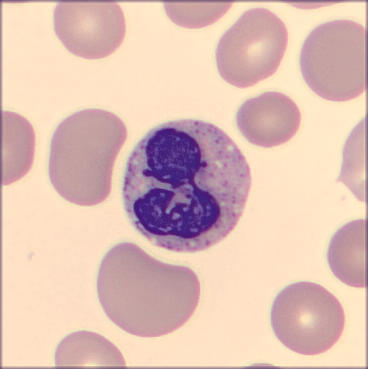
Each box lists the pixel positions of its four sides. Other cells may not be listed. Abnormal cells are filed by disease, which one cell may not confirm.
Stained blood film.
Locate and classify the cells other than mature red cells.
Neutrophil: left=120, top=117, right=253, bottom=256